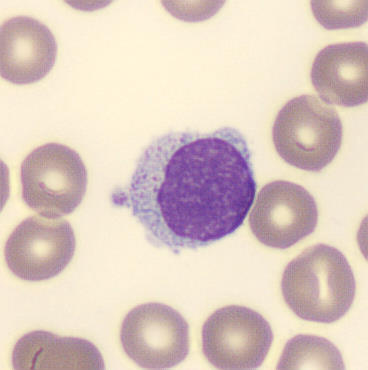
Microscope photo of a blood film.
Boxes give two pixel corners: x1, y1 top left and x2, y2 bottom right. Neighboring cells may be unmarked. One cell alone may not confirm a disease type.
x1=127 y1=123 x2=259 y2=255: large granular lymphocyte